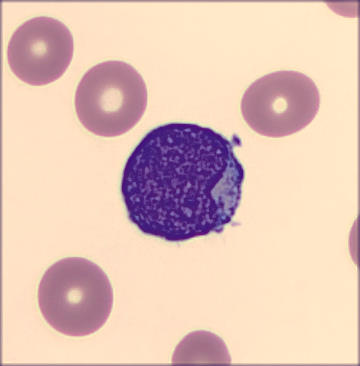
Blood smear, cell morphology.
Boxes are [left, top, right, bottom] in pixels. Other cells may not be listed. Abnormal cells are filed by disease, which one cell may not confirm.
Lymphoblast: [119, 119, 245, 243]